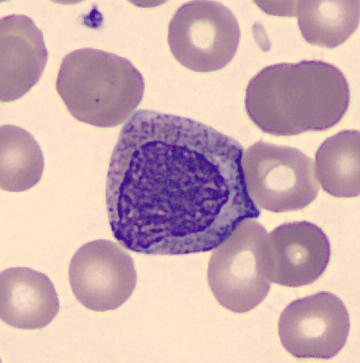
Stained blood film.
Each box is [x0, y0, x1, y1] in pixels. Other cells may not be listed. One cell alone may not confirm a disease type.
[101, 109, 255, 256]: myelocyte